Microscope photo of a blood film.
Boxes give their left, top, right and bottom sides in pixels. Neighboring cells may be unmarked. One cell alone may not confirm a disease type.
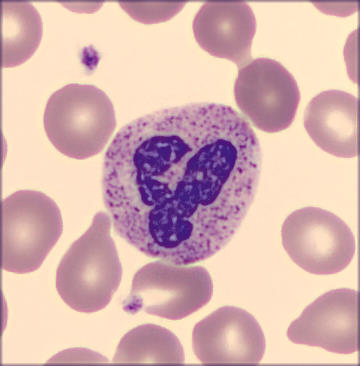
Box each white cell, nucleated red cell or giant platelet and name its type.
Neutrophil: left=100, top=100, right=262, bottom=266